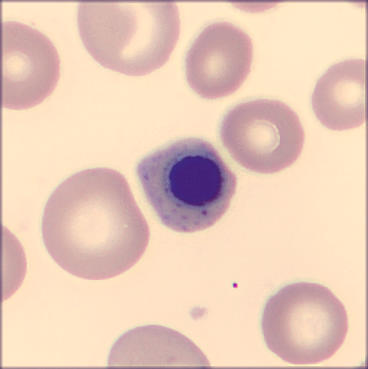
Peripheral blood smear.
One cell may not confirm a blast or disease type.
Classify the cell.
Erythroblast.